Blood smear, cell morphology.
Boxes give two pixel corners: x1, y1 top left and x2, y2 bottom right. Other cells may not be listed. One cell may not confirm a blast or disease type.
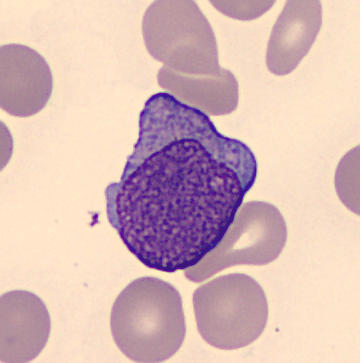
Myeloblast: x1=103 y1=92 x2=256 y2=275